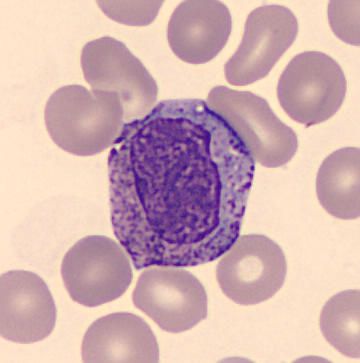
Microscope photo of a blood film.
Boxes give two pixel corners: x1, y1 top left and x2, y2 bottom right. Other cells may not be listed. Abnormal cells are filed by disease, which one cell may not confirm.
Myelocyte: x1=104 y1=98 x2=255 y2=270